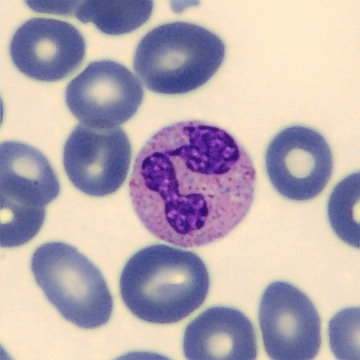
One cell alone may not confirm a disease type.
Blood smear, cell morphology.
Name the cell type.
This is a neutrophil.